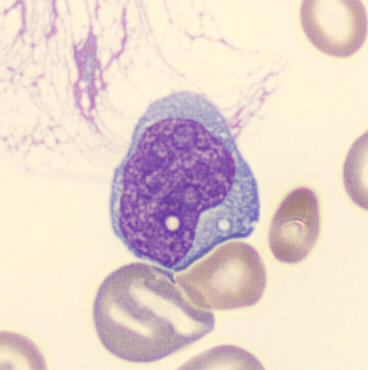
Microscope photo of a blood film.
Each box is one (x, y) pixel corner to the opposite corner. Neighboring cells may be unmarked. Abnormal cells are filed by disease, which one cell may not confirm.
Hyperbasophilic/activated lymphocyte: (107, 89) to (262, 272)